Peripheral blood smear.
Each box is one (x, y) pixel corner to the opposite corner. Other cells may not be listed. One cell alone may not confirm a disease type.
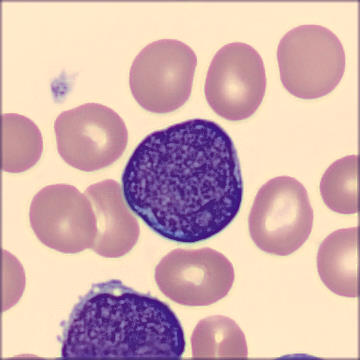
Undifferentiated blast: (32, 270) to (214, 351)
Undifferentiated blast: (121, 116) to (246, 244)